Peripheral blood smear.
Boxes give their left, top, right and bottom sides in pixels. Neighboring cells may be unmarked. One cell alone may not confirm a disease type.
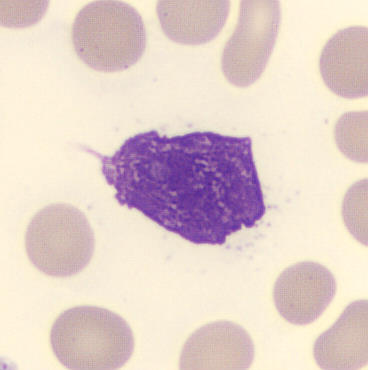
Lysed cell: left=101, top=124, right=267, bottom=250